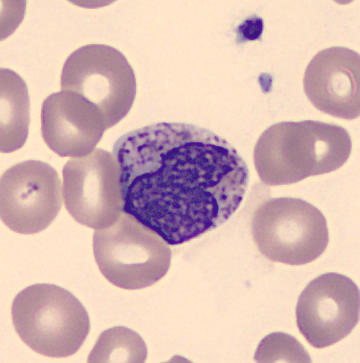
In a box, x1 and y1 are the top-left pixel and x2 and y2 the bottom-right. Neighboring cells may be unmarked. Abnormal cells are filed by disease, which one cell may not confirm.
Microscope photo of a blood film.
Metamyelocyte: x1=111 y1=119 x2=248 y2=247